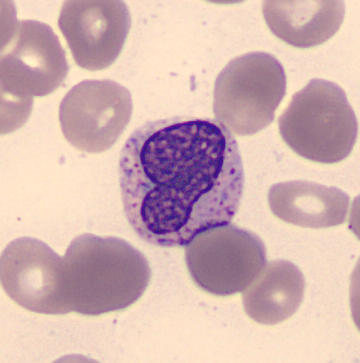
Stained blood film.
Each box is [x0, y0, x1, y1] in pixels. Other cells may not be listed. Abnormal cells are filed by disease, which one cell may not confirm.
Metamyelocyte: [116, 114, 245, 246]